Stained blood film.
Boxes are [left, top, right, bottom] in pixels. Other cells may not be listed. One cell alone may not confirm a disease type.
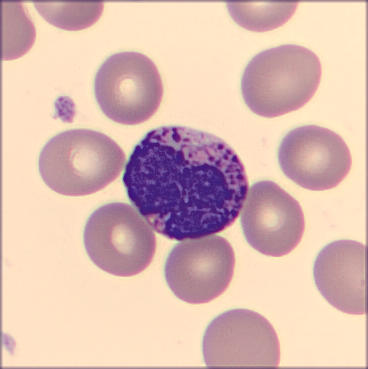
[123, 121, 248, 241]: basophil